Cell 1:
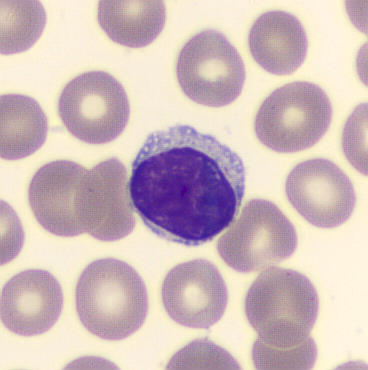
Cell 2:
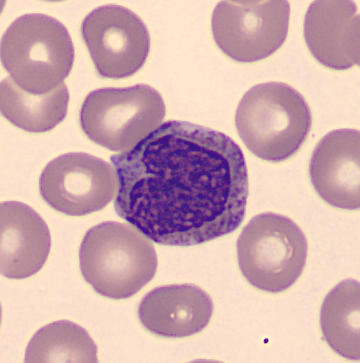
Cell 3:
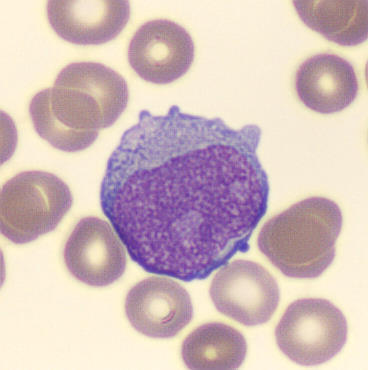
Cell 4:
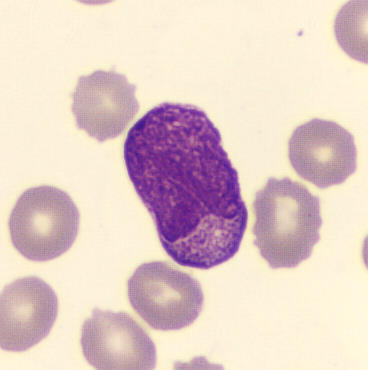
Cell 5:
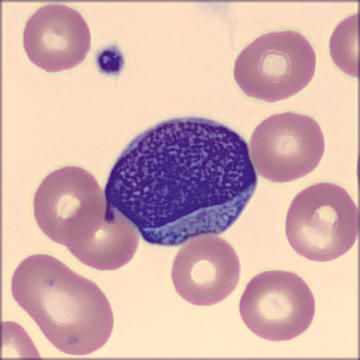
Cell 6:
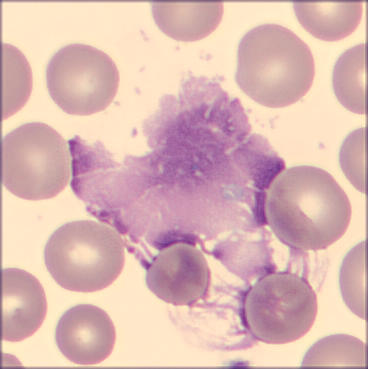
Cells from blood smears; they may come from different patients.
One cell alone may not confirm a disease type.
Cell 1: chronic lymphocytic leukemia cell
Cell 2: metamyelocyte
Cell 3: undifferentiated blast
Cell 4: acute promyelocytic leukemia (AML-M3) cell
Cell 5: myeloblast
Cell 6: lysed cell